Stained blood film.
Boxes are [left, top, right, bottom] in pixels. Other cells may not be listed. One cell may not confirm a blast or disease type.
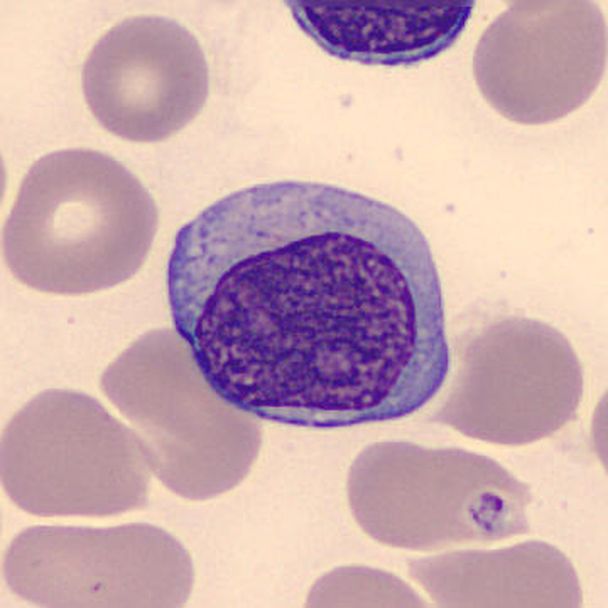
[164, 174, 454, 429]: marginal zone lymphoma cell